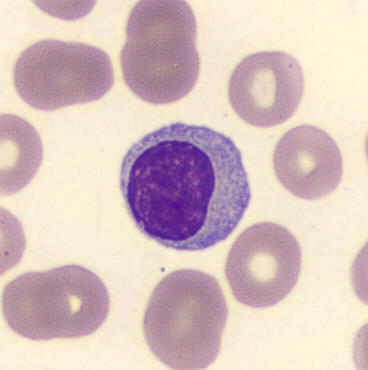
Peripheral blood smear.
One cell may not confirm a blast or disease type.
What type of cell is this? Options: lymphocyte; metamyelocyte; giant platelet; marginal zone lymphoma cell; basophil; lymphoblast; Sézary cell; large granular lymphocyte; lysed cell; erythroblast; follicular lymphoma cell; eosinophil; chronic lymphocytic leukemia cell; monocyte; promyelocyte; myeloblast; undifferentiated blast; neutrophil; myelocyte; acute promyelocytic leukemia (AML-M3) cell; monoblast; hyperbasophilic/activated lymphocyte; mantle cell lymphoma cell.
Lymphocyte.